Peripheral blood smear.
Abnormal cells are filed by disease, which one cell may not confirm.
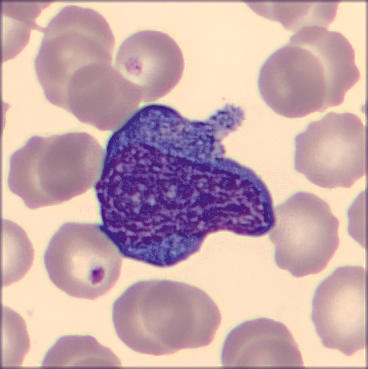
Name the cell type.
Hyperbasophilic/activated lymphocyte.